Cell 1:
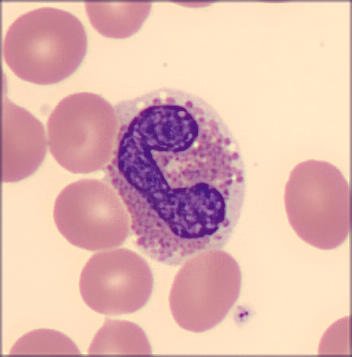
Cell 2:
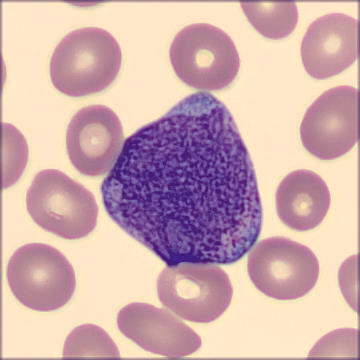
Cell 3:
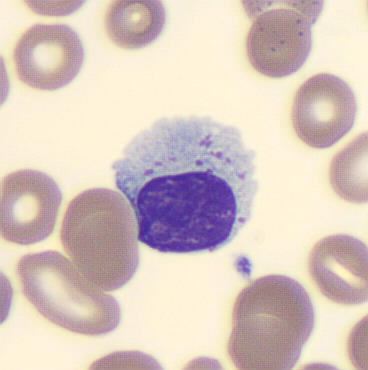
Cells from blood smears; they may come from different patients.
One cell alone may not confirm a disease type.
Cell 1: eosinophil
Cell 2: acute promyelocytic leukemia (AML-M3) cell
Cell 3: large granular lymphocyte